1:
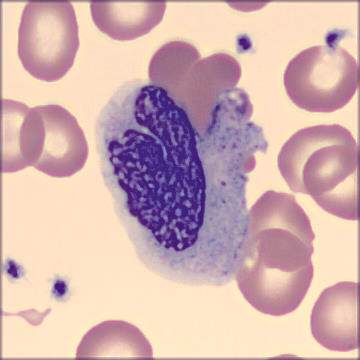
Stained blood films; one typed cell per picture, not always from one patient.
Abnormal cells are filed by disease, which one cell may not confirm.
Monocyte.
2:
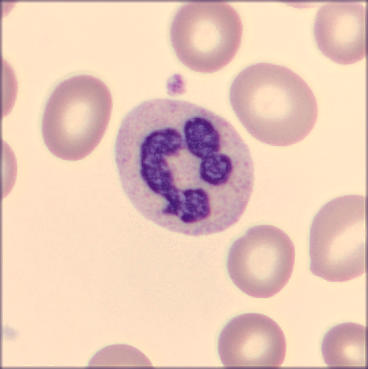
Neutrophil.
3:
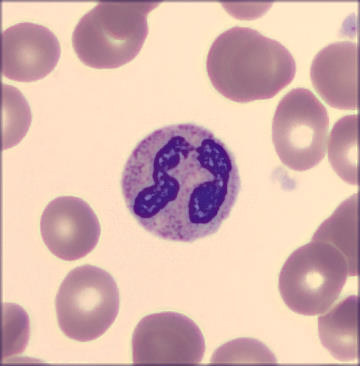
Neutrophil.
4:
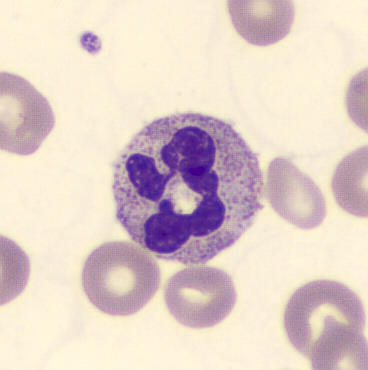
Neutrophil.